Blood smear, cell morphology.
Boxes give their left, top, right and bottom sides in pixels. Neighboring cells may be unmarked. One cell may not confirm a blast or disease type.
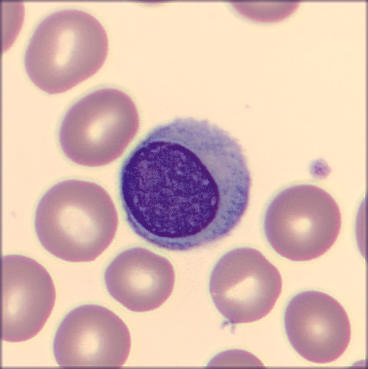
Lymphocyte: left=116, top=118, right=253, bottom=253